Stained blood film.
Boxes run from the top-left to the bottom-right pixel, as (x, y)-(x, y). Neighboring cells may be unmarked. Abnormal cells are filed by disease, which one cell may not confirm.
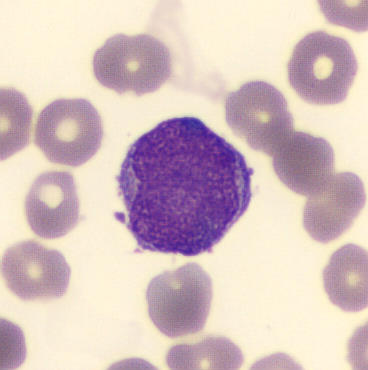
(113, 115)-(255, 259): acute promyelocytic leukemia (AML-M3) cell